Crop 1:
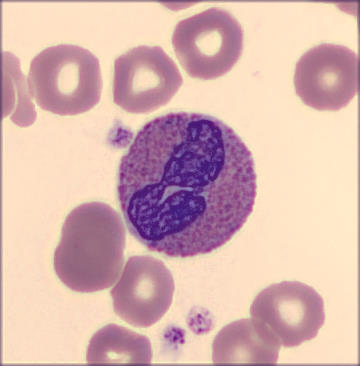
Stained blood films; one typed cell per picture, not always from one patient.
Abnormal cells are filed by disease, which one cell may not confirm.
Eosinophil.
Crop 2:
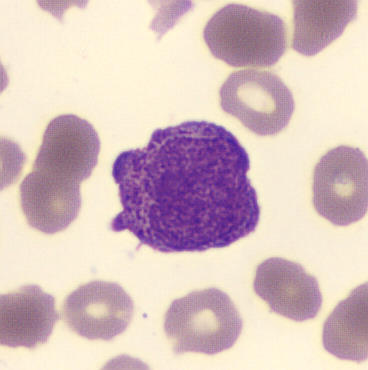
Acute promyelocytic leukemia (AML-M3) cell.
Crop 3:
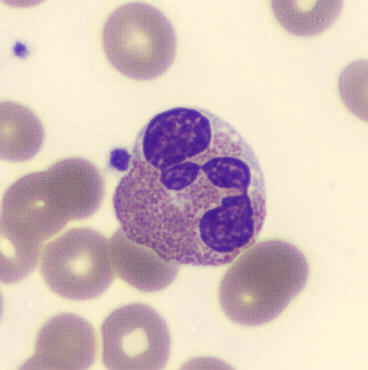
Eosinophil.
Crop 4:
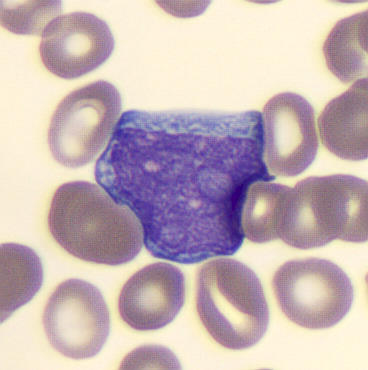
Myeloblast.
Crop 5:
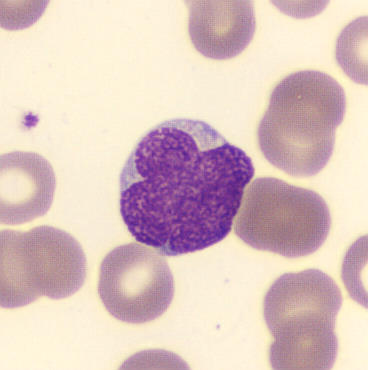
Monoblast.
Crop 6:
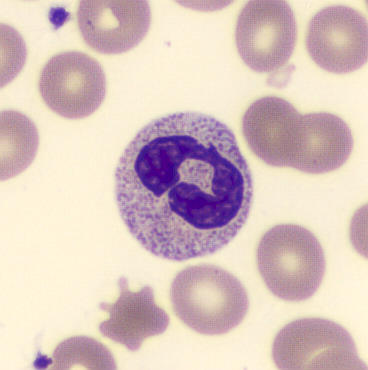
Neutrophil.